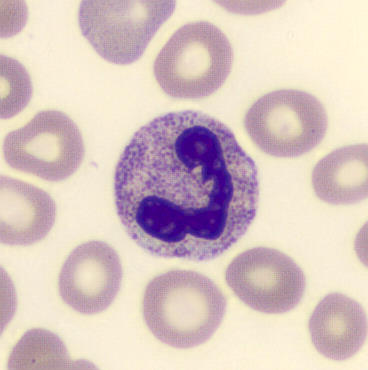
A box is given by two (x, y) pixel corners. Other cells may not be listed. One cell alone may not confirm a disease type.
Stained blood film.
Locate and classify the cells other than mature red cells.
Neutrophil: (111, 106)-(263, 263)